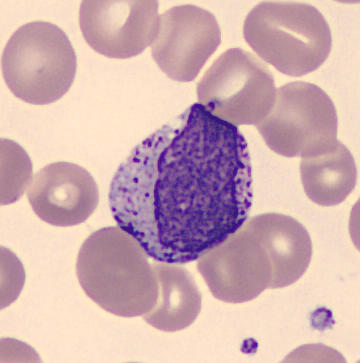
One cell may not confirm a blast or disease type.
Stained blood film.
Cell type: myelocyte.